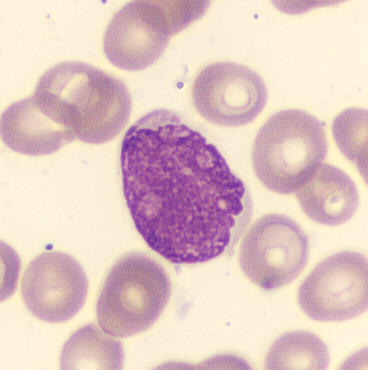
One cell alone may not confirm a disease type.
Blood smear, cell morphology.
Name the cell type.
Lymphoblast.